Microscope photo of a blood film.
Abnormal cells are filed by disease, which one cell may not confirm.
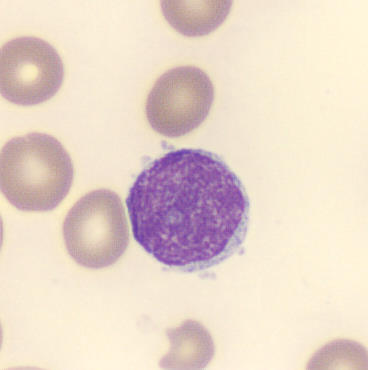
Classified as an undifferentiated blast.